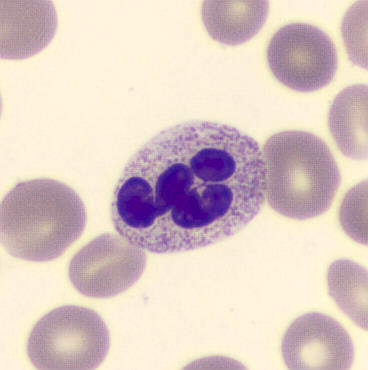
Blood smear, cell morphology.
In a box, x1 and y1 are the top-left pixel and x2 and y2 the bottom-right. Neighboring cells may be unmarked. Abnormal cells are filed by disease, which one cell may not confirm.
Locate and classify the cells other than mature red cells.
Neutrophil: x1=110 y1=118 x2=269 y2=257